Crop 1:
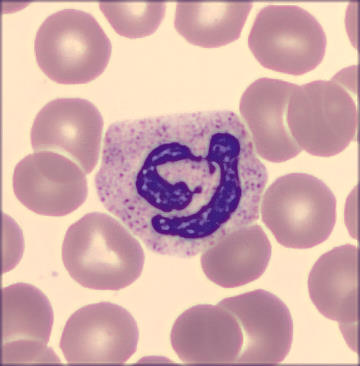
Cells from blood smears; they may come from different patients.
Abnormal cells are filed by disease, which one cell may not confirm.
Neutrophil.
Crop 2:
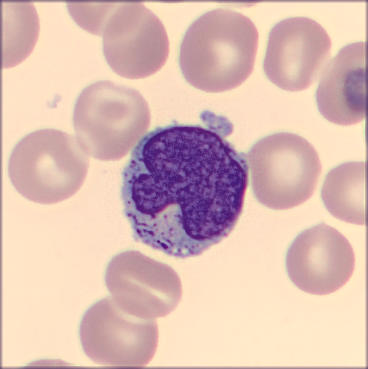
Large granular lymphocyte.